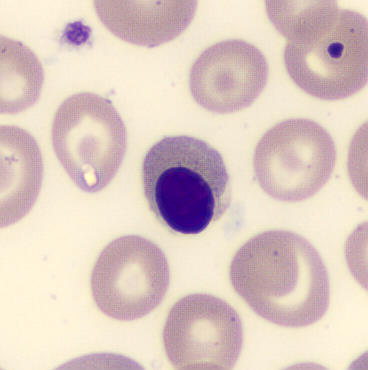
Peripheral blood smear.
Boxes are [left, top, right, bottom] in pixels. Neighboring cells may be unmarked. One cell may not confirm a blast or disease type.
Erythroblast: [141, 133, 232, 236]